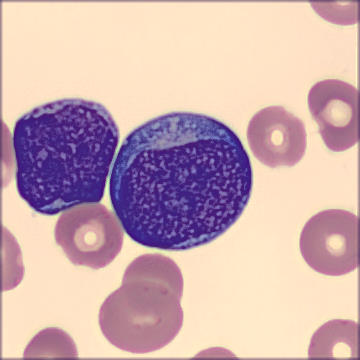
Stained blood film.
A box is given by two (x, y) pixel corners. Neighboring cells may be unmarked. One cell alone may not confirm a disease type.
Lymphoblast: (10, 96)-(120, 215)
Lymphoblast: (108, 110)-(256, 253)